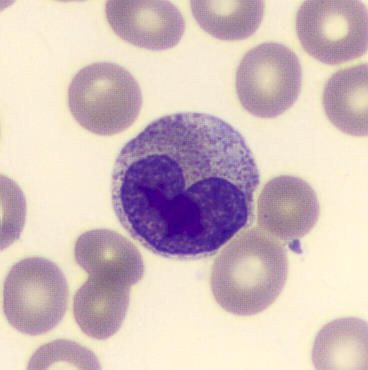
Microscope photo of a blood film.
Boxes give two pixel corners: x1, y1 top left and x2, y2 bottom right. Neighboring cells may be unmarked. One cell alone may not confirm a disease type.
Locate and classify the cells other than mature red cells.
Metamyelocyte: x1=109 y1=106 x2=262 y2=259